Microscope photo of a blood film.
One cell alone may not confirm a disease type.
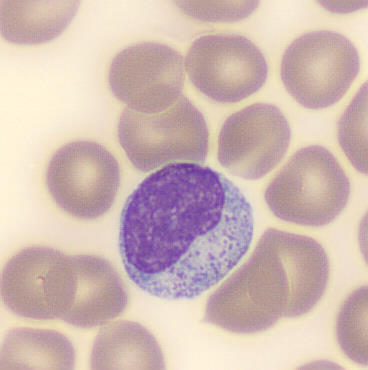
Classified as a large granular lymphocyte.